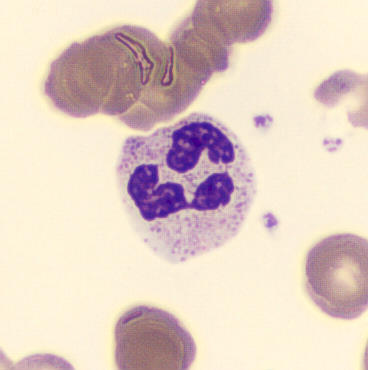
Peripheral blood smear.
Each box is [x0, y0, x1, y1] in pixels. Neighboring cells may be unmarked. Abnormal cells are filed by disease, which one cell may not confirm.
Neutrophil: [114, 111, 259, 266]